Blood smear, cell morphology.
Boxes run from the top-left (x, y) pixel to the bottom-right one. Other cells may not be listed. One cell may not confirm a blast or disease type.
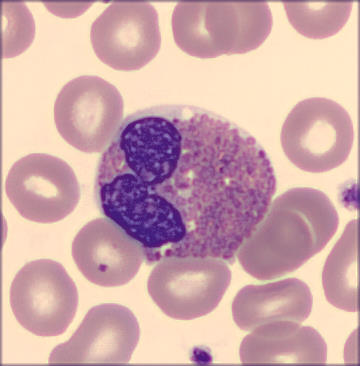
(94, 100) to (275, 264): eosinophil